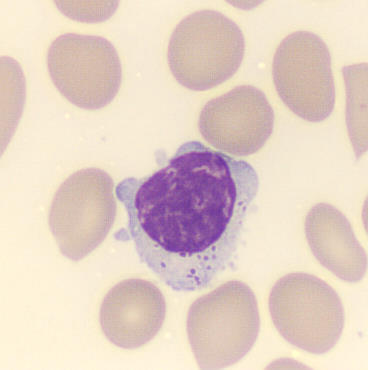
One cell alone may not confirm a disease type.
Peripheral blood smear.
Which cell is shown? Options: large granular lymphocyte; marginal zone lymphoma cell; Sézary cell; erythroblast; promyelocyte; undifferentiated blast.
Large granular lymphocyte.